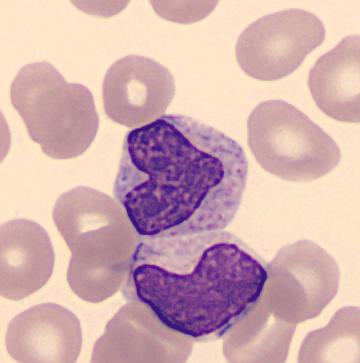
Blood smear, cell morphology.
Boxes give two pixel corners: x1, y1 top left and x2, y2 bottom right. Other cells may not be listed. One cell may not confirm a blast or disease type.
Metamyelocyte: x1=114 y1=111 x2=249 y2=240